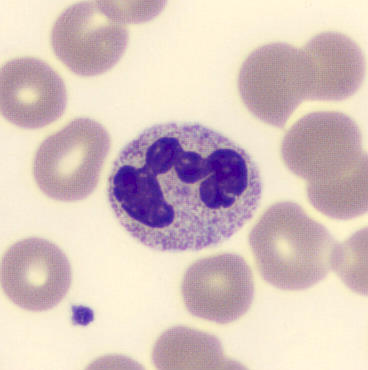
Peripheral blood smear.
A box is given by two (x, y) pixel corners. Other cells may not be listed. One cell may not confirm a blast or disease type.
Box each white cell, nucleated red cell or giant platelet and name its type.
Neutrophil: (104, 118)-(263, 255)